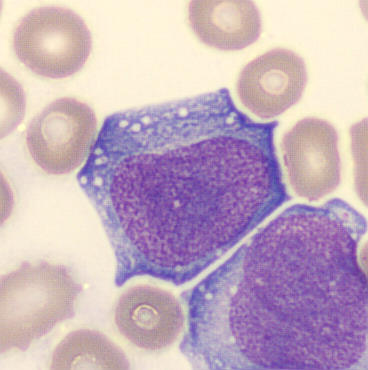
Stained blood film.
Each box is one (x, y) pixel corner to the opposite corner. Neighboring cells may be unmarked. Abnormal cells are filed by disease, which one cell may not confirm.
(77, 86) to (287, 289): monoblast
(197, 214) to (368, 328): monoblast